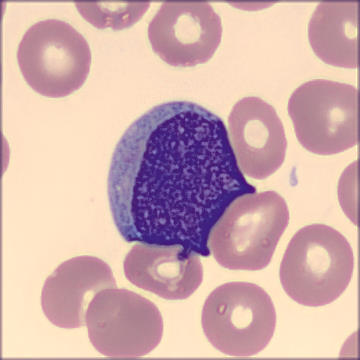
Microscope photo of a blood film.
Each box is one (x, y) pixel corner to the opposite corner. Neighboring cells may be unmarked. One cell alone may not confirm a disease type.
Undifferentiated blast: (105, 99) to (248, 259)